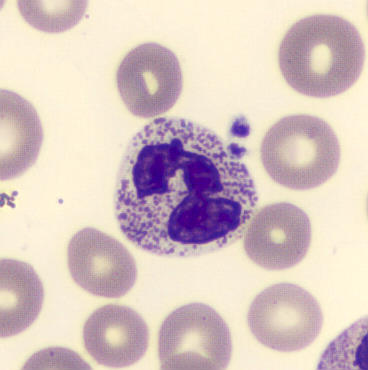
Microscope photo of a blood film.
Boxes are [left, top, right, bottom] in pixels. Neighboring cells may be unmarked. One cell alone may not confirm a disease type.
Neutrophil: [111, 116, 258, 261]